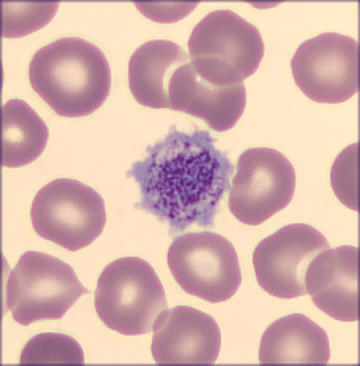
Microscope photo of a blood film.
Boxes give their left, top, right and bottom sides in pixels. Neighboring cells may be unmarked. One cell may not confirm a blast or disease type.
Giant platelet: left=130, top=125, right=231, bottom=232